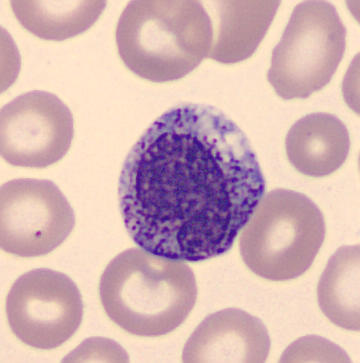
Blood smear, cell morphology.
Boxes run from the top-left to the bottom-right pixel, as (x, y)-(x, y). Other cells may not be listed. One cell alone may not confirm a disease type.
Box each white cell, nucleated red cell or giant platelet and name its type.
Metamyelocyte: (115, 102)-(265, 264)